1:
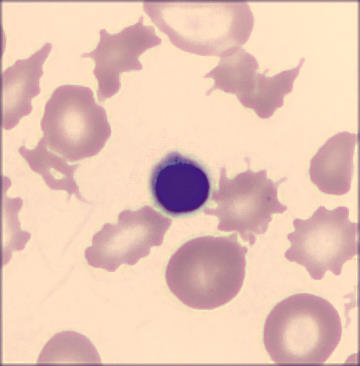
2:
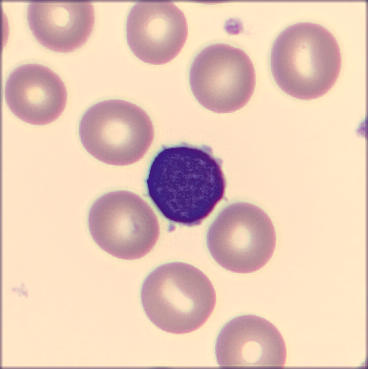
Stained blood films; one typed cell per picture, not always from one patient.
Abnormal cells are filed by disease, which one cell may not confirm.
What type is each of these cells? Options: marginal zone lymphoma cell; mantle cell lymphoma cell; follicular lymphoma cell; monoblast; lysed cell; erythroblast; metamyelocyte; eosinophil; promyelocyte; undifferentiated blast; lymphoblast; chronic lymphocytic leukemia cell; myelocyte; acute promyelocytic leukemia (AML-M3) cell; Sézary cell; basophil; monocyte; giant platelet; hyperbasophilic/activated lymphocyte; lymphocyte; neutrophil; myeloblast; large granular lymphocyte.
1: erythroblast
2: lymphocyte